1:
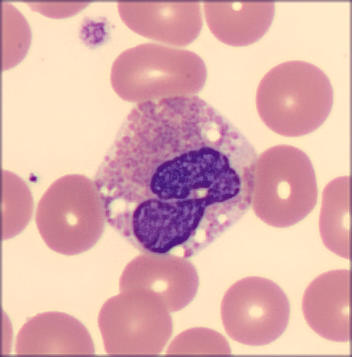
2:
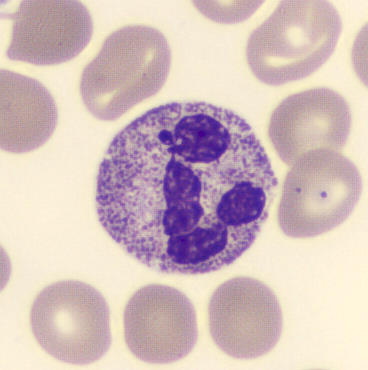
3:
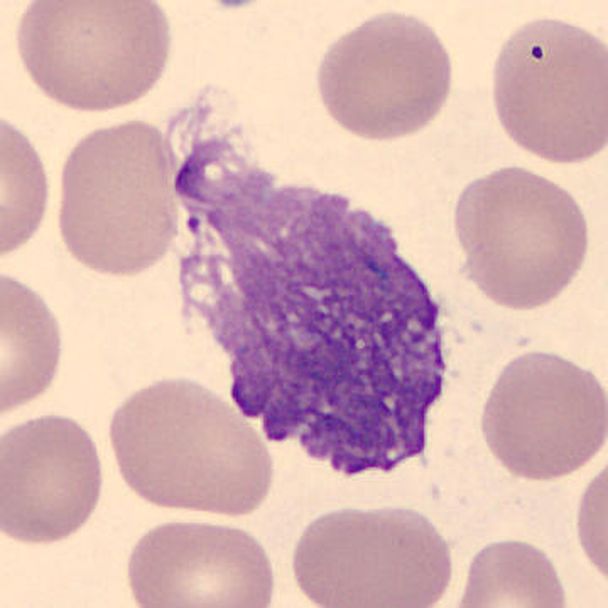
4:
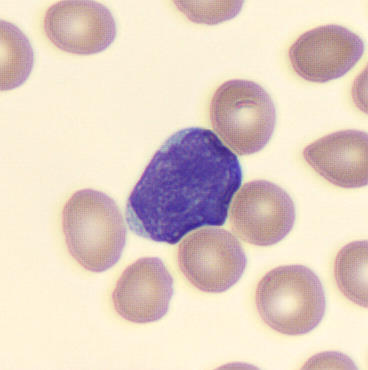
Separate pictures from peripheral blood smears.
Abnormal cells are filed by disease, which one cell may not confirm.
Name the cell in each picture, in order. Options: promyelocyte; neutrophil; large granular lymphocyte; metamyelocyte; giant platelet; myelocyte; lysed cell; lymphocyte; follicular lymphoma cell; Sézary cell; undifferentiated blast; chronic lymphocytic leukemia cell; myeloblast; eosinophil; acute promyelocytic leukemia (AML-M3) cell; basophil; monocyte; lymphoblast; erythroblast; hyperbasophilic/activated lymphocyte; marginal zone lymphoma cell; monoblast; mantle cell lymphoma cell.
1: eosinophil
2: neutrophil
3: lysed cell
4: lymphoblast